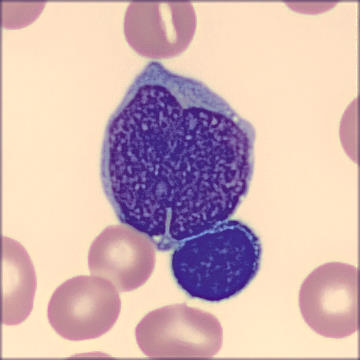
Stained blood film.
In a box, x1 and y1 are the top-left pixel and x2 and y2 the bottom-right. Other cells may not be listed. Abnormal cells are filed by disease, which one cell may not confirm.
Undifferentiated blast: x1=96 y1=60 x2=256 y2=250
Lymphocyte: x1=161 y1=208 x2=258 y2=293